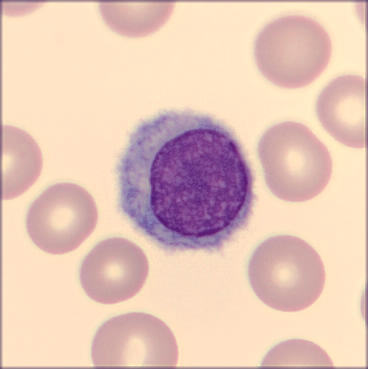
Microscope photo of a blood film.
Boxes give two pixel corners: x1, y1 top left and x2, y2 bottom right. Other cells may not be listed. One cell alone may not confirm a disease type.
Marginal zone lymphoma cell: x1=114 y1=106 x2=255 y2=254